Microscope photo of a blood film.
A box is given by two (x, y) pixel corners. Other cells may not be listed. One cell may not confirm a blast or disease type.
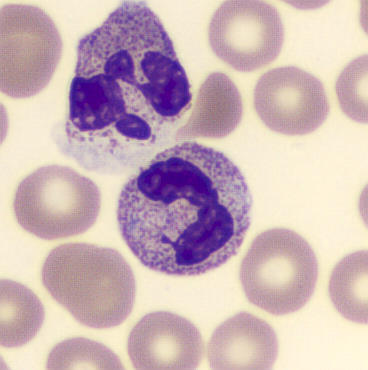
Neutrophil: (59, 0)-(193, 176)
Neutrophil: (116, 140)-(255, 280)